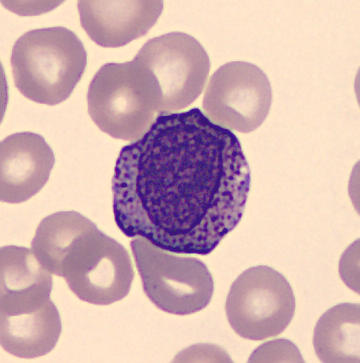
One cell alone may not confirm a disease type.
Blood smear, cell morphology.
The cell is a myelocyte.